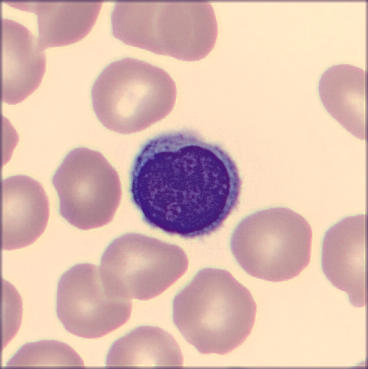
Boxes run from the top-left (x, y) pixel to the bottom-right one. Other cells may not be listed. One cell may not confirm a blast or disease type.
Microscope photo of a blood film.
(128, 127) to (241, 239): lymphocyte